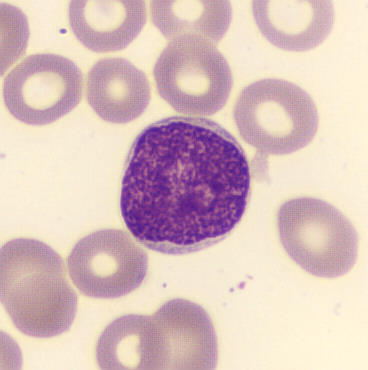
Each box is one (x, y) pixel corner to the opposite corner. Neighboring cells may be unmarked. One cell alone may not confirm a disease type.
Stained blood film.
Myeloblast: (116, 115) to (253, 257)